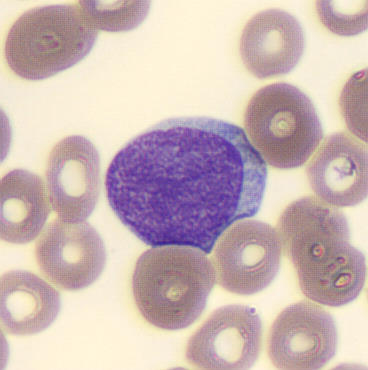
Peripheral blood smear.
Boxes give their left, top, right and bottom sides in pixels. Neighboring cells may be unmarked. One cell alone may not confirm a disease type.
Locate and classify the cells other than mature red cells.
Undifferentiated blast: left=101, top=110, right=270, bottom=257